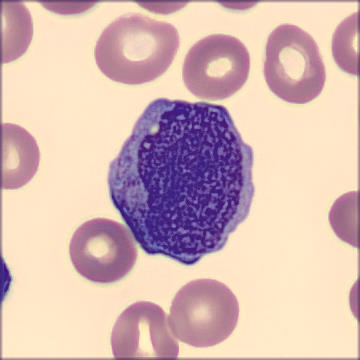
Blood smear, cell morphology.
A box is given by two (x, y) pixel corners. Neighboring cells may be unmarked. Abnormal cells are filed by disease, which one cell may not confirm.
Acute promyelocytic leukemia (AML-M3) cell: (106, 97)-(256, 266)